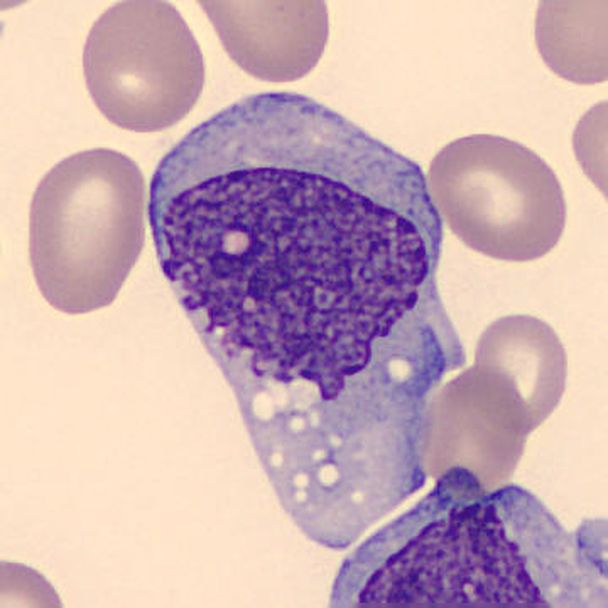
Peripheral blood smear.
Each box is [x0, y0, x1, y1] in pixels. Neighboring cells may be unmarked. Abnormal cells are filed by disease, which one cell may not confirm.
[152, 83, 460, 557]: hyperbasophilic/activated lymphocyte